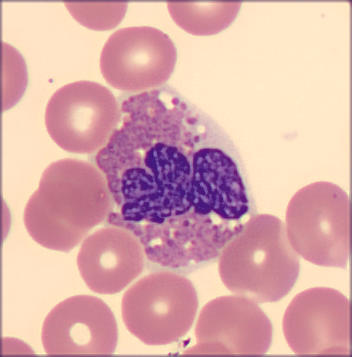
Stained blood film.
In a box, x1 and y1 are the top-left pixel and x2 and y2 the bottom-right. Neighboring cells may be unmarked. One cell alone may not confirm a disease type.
x1=95 y1=82 x2=252 y2=275: eosinophil